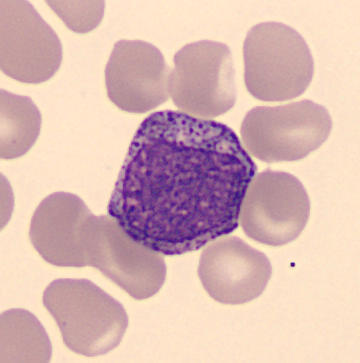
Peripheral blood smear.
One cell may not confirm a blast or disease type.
Myelocyte.